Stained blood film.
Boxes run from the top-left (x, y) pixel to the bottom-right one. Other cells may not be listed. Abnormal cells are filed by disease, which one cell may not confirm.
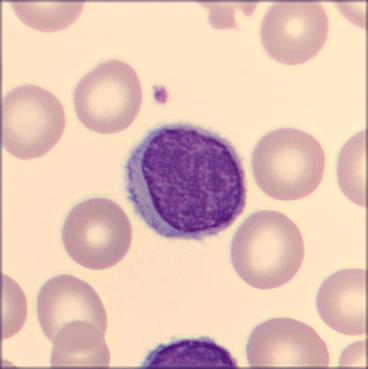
Marginal zone lymphoma cell: (125, 120) to (246, 242)